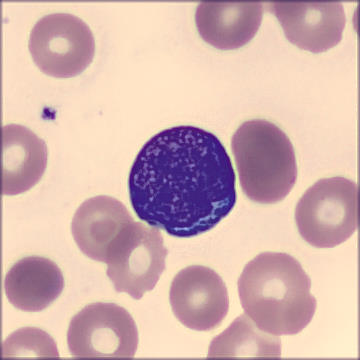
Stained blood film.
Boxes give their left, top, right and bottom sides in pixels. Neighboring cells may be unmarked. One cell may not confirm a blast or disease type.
Undifferentiated blast: left=126, top=121, right=237, bottom=238